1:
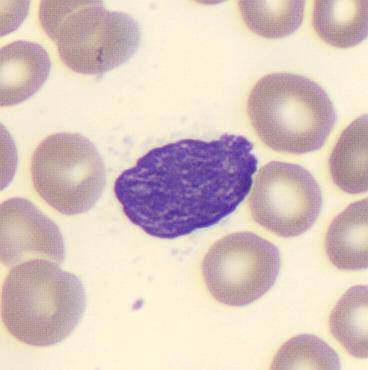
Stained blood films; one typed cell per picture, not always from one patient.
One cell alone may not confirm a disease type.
Lysed cell.
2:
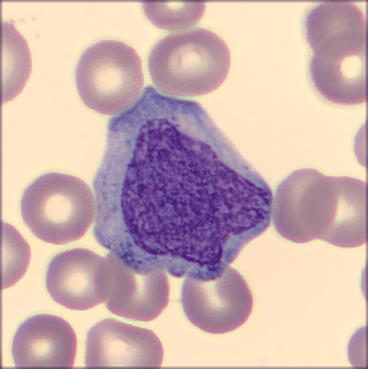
Monoblast.